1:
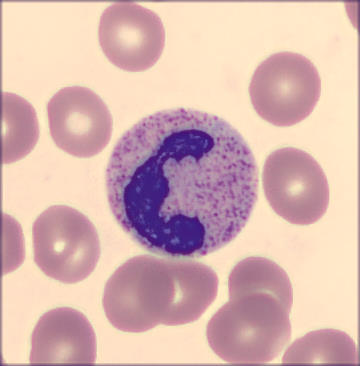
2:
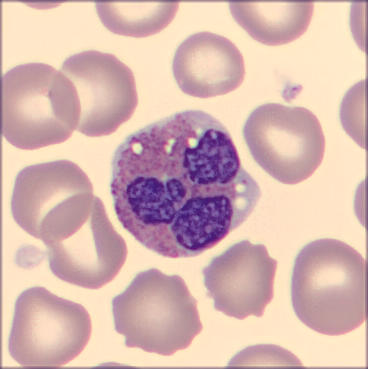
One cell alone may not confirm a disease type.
Cells from blood smears; they may come from different patients.
1: neutrophil
2: eosinophil